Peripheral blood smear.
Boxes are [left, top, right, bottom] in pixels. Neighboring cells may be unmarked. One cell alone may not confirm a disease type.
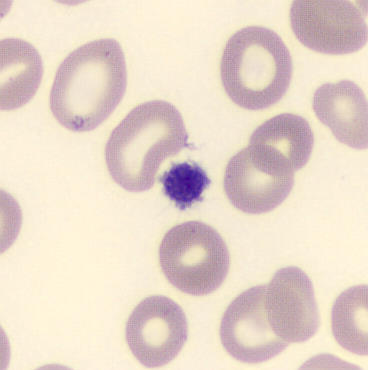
Giant platelet: [154, 152, 217, 207]